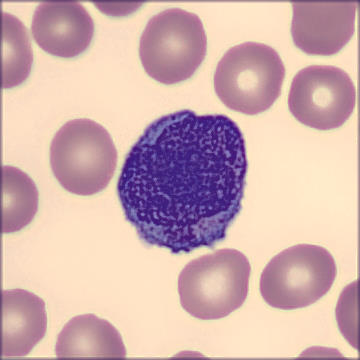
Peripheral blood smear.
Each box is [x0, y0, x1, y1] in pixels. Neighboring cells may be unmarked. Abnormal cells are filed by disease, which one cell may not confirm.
[116, 107, 252, 255]: acute promyelocytic leukemia (AML-M3) cell